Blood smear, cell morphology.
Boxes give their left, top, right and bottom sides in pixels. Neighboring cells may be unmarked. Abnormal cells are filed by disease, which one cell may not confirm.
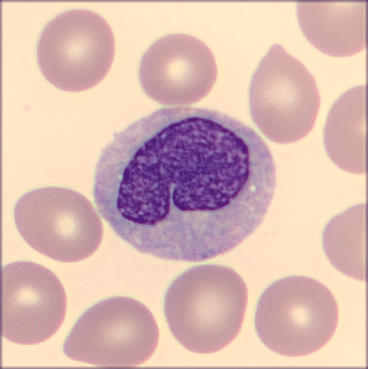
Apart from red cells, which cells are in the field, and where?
Monocyte: left=92, top=102, right=273, bottom=264